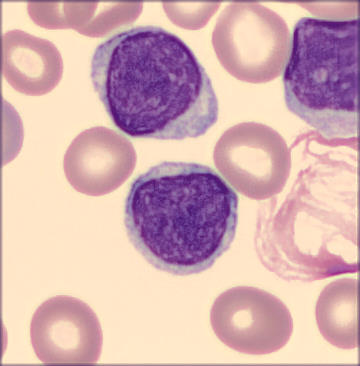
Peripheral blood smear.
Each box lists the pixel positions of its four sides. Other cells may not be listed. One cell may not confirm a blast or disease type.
left=91, top=25, right=217, bottom=140: chronic lymphocytic leukemia cell
left=124, top=158, right=238, bottom=276: chronic lymphocytic leukemia cell
left=280, top=15, right=358, bottom=140: chronic lymphocytic leukemia cell
3 cells are marked: chronic lymphocytic leukemia cell (3).